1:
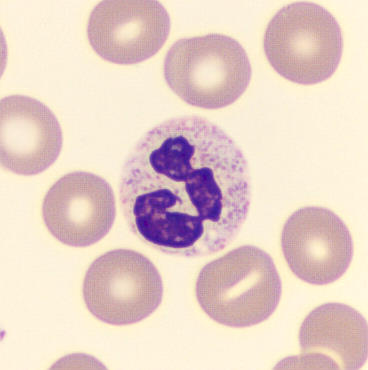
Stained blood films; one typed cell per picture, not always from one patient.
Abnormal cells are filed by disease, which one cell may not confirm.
Neutrophil.
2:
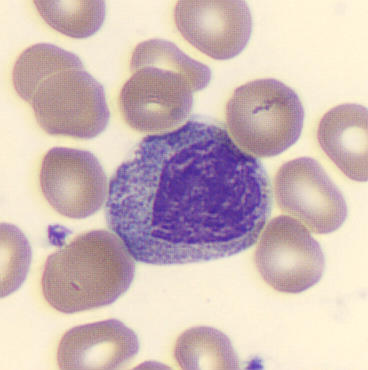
Promyelocyte.
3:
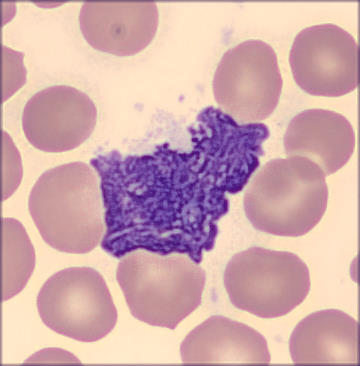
Lysed cell.
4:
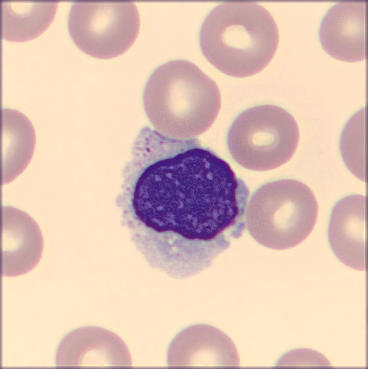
Large granular lymphocyte.